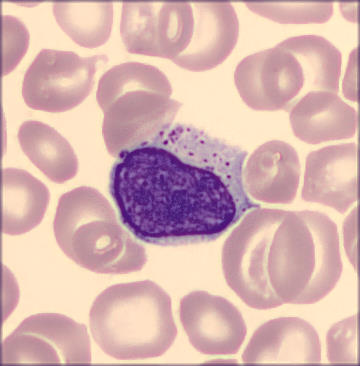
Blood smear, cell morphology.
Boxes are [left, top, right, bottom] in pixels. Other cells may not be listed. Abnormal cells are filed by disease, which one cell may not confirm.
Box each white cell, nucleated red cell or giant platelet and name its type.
Large granular lymphocyte: [106, 122, 249, 250]